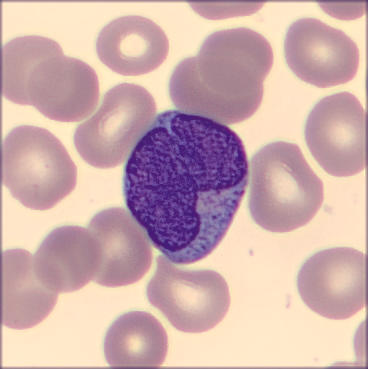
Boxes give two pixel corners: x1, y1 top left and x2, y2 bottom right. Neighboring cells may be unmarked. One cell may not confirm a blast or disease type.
Blood smear, cell morphology.
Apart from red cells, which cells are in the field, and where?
Myeloblast: x1=121 y1=110 x2=251 y2=264